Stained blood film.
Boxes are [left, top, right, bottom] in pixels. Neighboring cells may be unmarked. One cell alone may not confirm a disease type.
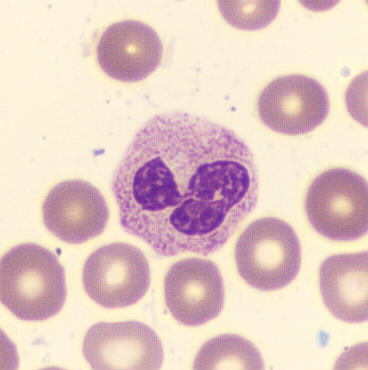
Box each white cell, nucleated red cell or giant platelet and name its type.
Neutrophil: [111, 109, 262, 260]